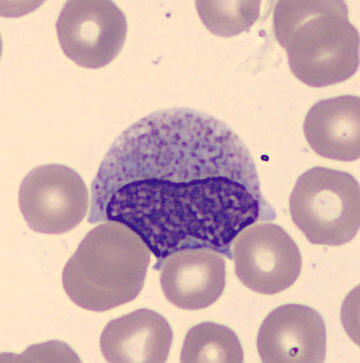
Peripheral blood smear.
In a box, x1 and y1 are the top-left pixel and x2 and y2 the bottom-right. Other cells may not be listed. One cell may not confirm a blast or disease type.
Metamyelocyte: x1=89 y1=104 x2=263 y2=268